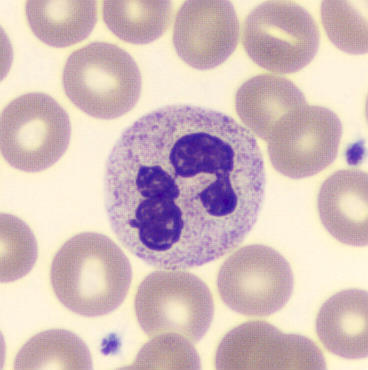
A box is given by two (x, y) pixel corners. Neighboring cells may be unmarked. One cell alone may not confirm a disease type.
Microscope photo of a blood film.
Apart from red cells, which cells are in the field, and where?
Neutrophil: (101, 102)-(267, 271)